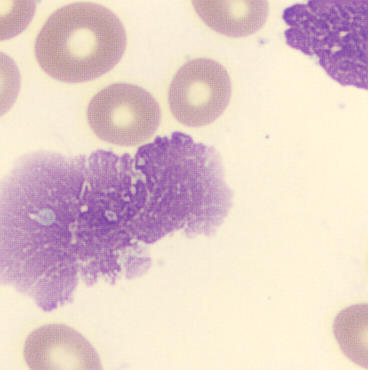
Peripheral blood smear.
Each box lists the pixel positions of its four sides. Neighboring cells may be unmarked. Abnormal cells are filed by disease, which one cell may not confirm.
Lysed cell: left=0, top=130, right=218, bottom=307